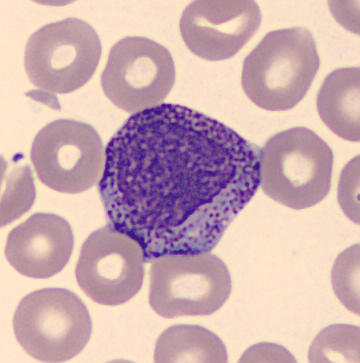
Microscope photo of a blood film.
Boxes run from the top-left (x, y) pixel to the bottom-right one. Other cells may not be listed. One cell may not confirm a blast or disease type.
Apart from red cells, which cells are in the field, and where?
Myelocyte: (95, 98) to (259, 262)